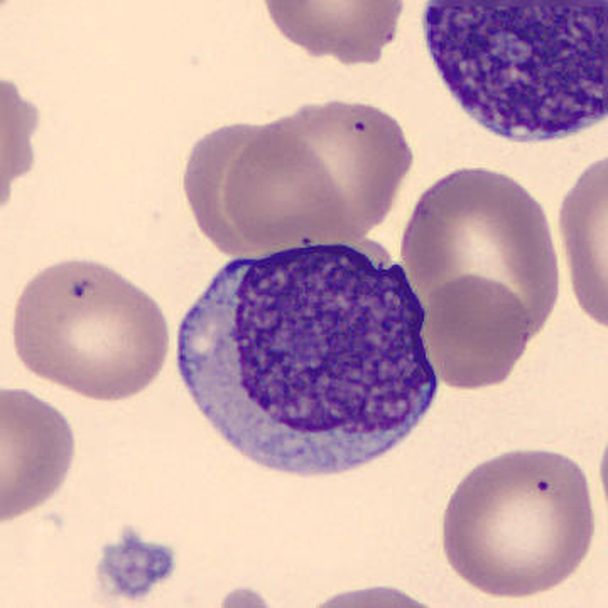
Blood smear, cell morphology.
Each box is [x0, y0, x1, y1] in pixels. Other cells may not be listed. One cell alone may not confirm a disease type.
Myeloblast: [174, 227, 439, 480]
Myeloblast: [432, 0, 608, 132]